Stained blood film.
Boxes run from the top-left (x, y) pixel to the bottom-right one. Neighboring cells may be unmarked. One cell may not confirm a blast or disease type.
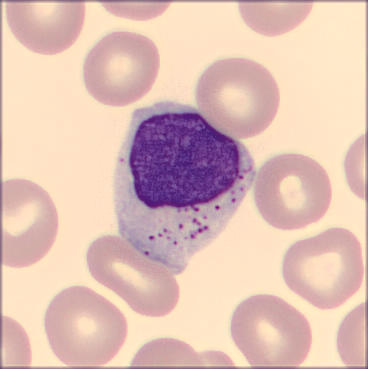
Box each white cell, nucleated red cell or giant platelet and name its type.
Large granular lymphocyte: (109, 99) to (253, 275)